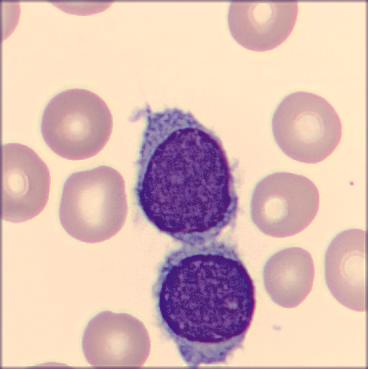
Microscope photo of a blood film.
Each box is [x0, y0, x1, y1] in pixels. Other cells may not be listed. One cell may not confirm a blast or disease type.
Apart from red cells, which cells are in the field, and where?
Marginal zone lymphoma cell: [130, 104, 239, 247]
Marginal zone lymphoma cell: [144, 237, 251, 348]